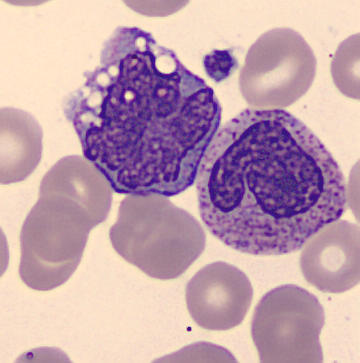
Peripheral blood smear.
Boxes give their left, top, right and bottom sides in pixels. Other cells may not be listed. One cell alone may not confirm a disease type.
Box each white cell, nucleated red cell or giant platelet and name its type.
Monocyte: left=56, top=35, right=219, bottom=208
Metamyelocyte: left=193, top=105, right=342, bottom=256